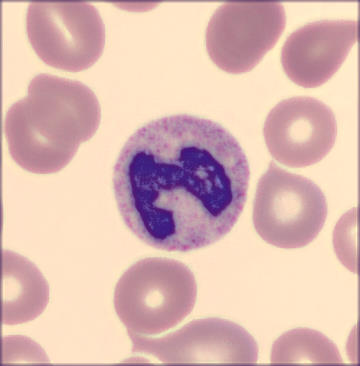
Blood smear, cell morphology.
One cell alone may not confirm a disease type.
This is a neutrophil.